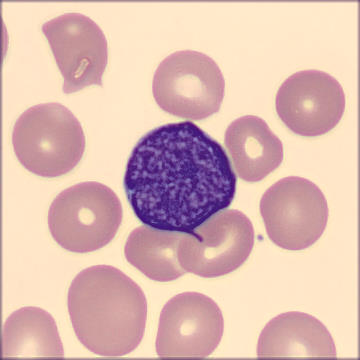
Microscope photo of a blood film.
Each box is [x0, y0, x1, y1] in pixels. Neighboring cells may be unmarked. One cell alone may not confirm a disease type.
Undifferentiated blast: [122, 120, 237, 236]